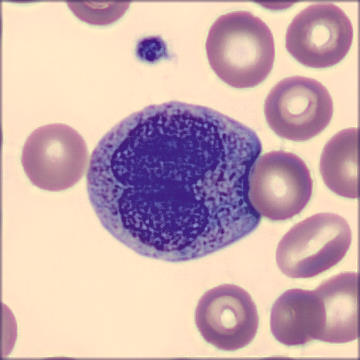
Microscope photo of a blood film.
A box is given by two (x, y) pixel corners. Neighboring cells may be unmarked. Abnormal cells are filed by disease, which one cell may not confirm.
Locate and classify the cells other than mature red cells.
Acute promyelocytic leukemia (AML-M3) cell: (86, 98)-(264, 265)